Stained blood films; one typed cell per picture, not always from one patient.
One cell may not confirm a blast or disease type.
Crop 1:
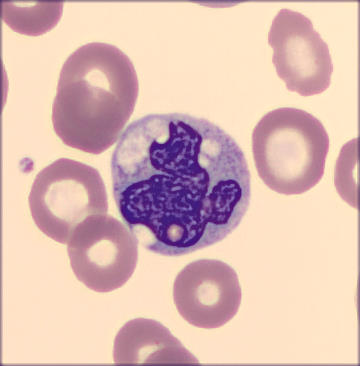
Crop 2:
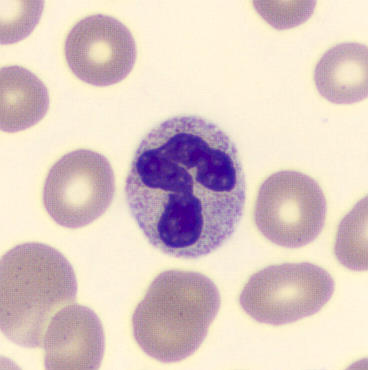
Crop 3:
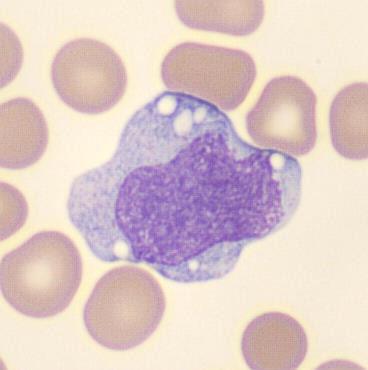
Crop 1: monocyte
Crop 2: neutrophil
Crop 3: monocyte